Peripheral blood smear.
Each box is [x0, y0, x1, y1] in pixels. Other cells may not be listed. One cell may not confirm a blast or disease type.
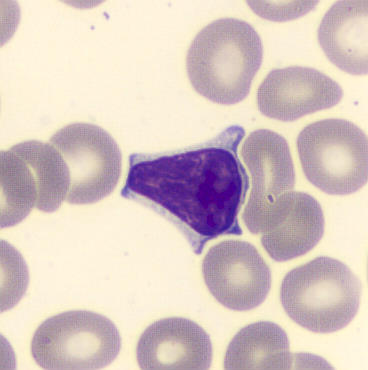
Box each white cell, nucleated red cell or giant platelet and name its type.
Chronic lymphocytic leukemia cell: [121, 123, 252, 256]